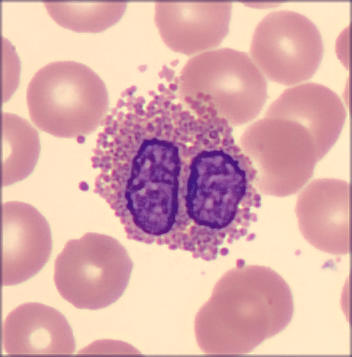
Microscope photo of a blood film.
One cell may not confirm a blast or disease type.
Cell type: eosinophil.